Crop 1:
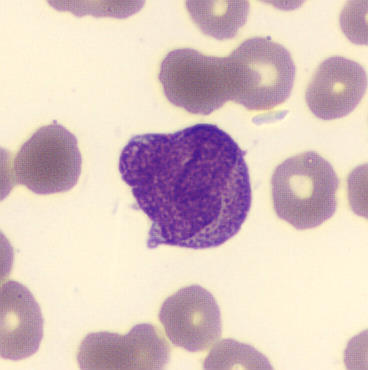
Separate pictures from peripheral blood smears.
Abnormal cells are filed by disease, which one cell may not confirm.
Acute promyelocytic leukemia (AML-M3) cell.
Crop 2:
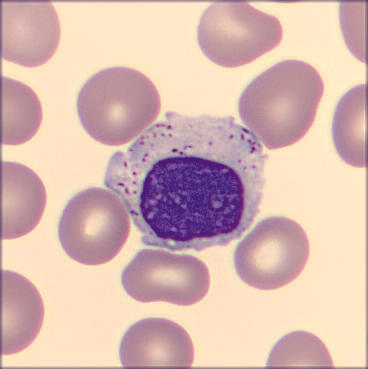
Large granular lymphocyte.
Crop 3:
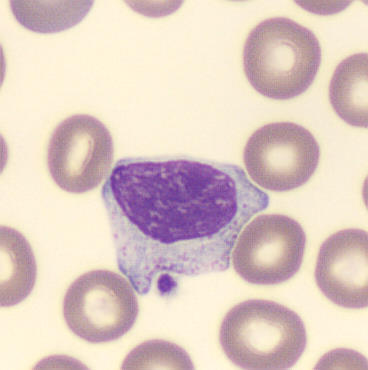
Large granular lymphocyte.
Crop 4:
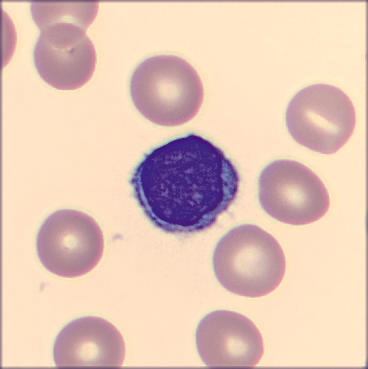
Lymphocyte.